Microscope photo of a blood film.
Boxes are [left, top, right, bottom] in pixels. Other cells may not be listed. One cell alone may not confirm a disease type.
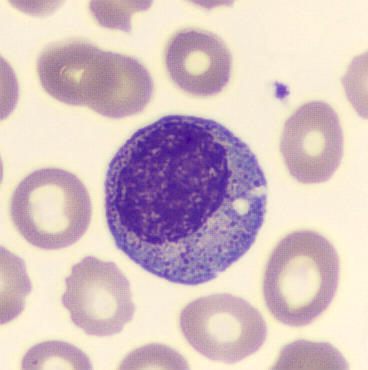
Promyelocyte: [100, 110, 268, 287]